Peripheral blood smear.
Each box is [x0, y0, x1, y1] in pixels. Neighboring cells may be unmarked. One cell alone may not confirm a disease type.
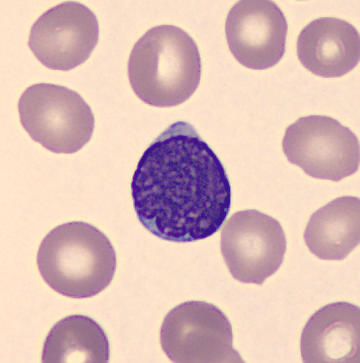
Lymphoblast: [128, 119, 232, 245]